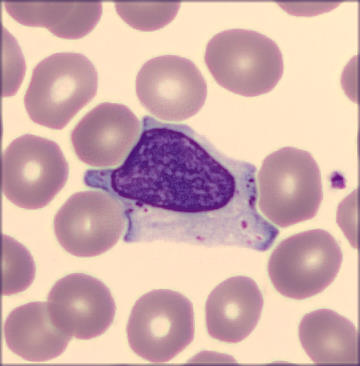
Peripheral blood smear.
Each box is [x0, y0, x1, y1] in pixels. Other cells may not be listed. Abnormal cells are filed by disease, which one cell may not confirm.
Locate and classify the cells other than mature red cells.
Large granular lymphocyte: [99, 118, 273, 253]